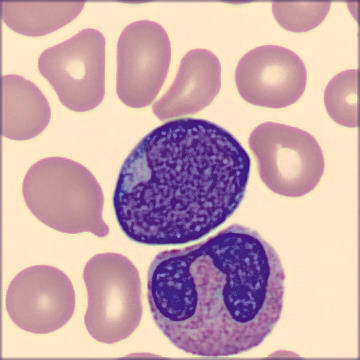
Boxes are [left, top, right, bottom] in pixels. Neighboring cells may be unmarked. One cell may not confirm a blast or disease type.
Peripheral blood smear.
Undifferentiated blast: [112, 116, 252, 247]